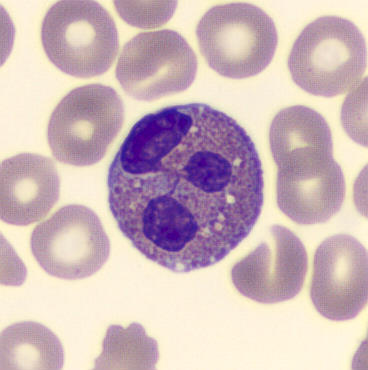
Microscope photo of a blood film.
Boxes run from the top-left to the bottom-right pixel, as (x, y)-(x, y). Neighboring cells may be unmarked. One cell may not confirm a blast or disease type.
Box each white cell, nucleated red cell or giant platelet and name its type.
Eosinophil: (105, 100)-(267, 275)